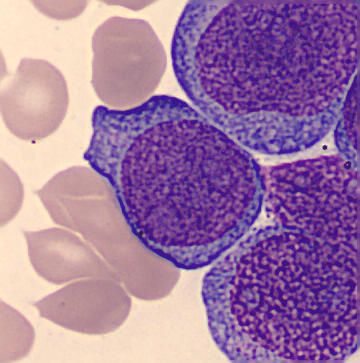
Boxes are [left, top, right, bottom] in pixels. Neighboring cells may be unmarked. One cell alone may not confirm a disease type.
Peripheral blood smear.
Monoblast: [77, 96, 231, 224]
Monoblast: [205, 218, 360, 329]